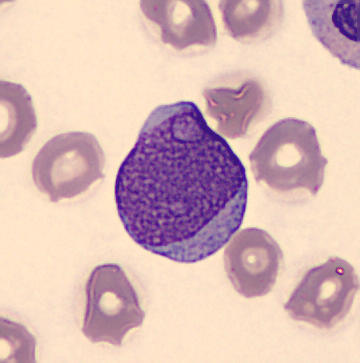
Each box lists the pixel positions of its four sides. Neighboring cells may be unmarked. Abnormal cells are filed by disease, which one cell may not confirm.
Blood smear, cell morphology.
left=111, top=102, right=250, bottom=264: myeloblast
left=298, top=0, right=360, bottom=72: myeloblast